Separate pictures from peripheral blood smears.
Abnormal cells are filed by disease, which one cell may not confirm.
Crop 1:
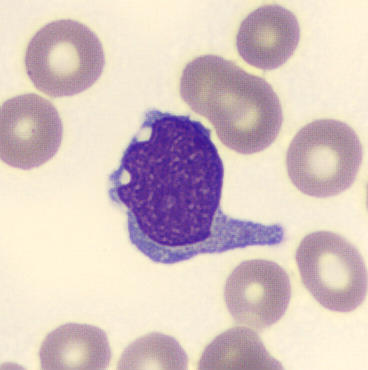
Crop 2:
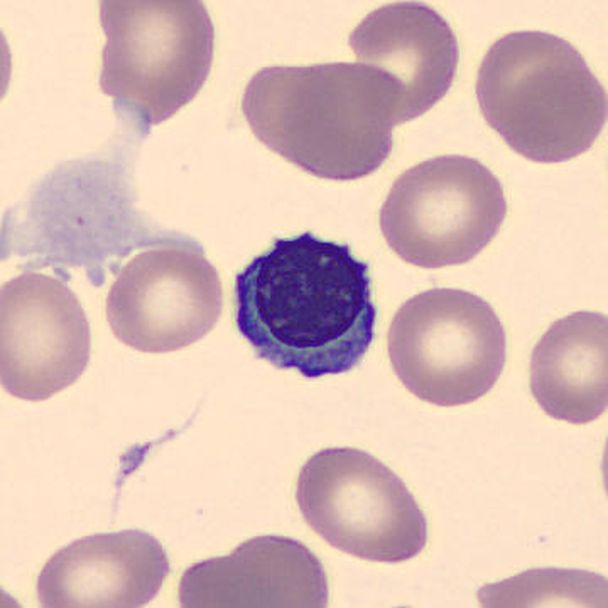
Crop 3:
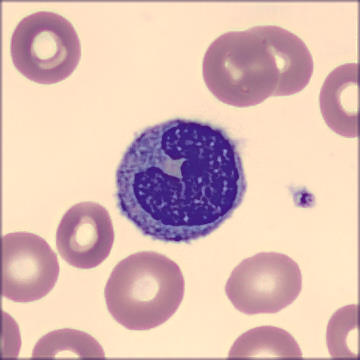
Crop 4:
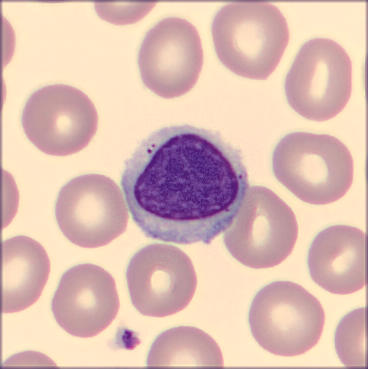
Crop 1: undifferentiated blast
Crop 2: erythroblast
Crop 3: monocyte
Crop 4: chronic lymphocytic leukemia cell